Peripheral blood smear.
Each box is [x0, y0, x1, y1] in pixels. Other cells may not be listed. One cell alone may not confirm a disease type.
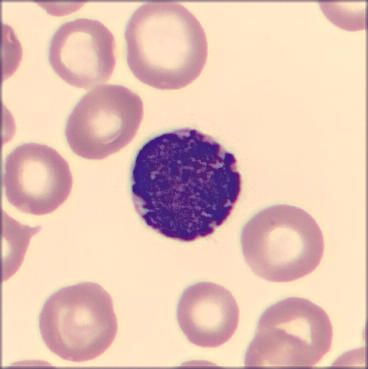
Basophil: [128, 125, 242, 241]